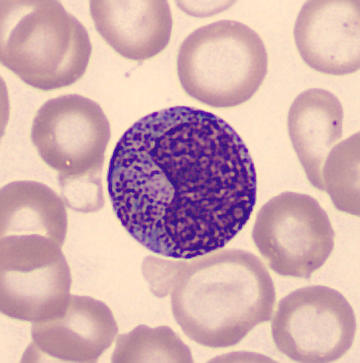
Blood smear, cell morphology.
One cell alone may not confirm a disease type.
Promyelocyte.